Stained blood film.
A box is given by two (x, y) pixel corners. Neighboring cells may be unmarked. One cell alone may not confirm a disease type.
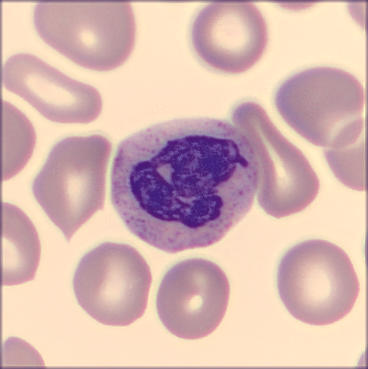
Neutrophil: (108, 116)-(259, 255)